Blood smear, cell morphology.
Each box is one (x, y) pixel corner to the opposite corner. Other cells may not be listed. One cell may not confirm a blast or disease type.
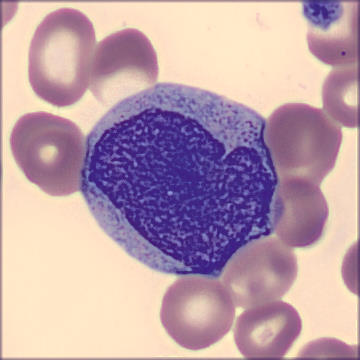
Acute promyelocytic leukemia (AML-M3) cell: (78, 80) to (278, 277)